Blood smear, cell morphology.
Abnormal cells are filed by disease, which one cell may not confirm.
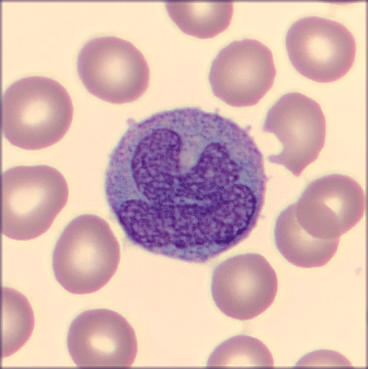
Monocyte.